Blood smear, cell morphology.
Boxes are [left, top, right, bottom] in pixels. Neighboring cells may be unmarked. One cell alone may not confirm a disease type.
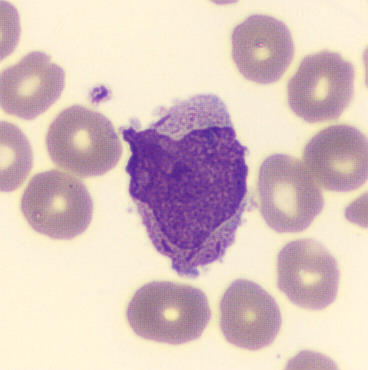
Acute promyelocytic leukemia (AML-M3) cell: [123, 92, 253, 279]